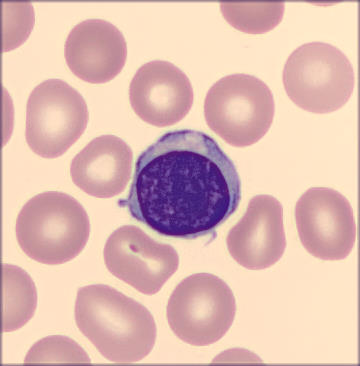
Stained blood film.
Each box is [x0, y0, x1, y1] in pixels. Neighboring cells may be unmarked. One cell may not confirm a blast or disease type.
[127, 126, 241, 239]: lymphocyte